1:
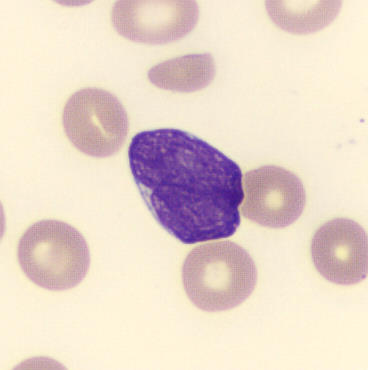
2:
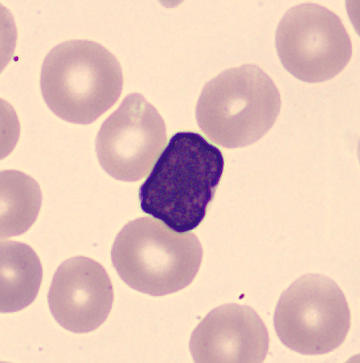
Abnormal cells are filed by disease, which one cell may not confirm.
Separate pictures from peripheral blood smears.
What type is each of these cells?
1: mantle cell lymphoma cell
2: follicular lymphoma cell